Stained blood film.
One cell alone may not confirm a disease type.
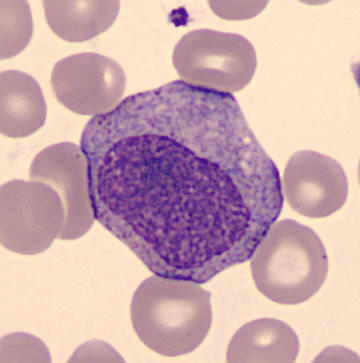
The cell is a monocyte.